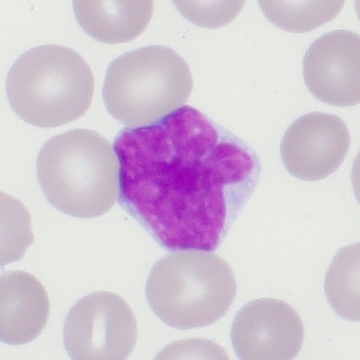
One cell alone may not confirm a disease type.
Stained blood film.
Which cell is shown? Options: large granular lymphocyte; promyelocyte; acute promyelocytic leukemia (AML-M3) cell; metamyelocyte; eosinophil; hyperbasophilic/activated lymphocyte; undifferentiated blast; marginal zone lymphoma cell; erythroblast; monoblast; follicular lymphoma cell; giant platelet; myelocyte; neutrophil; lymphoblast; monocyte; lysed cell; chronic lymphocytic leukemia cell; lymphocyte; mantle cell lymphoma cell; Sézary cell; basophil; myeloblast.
Follicular lymphoma cell.